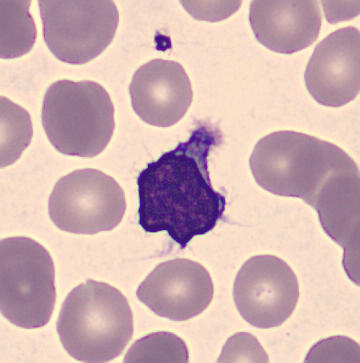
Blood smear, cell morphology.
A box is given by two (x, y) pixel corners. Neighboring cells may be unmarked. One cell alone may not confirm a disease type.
Lymphocyte: (135, 121)-(225, 248)